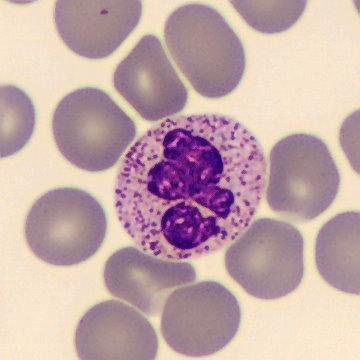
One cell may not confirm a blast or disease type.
Microscope photo of a blood film.
Cell type: neutrophil.